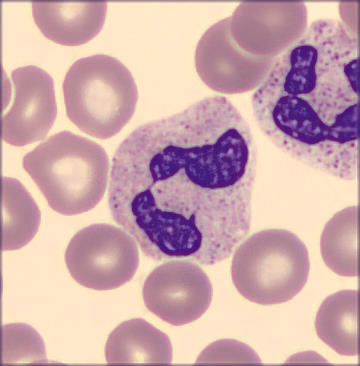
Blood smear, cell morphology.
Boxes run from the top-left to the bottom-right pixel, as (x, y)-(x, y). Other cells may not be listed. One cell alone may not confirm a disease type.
Neutrophil: (108, 98)-(258, 268)